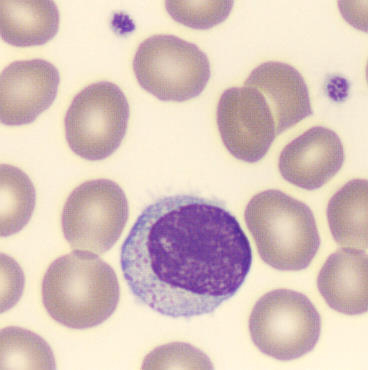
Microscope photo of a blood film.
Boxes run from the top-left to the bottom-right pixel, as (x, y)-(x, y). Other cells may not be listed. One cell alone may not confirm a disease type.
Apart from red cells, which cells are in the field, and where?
Large granular lymphocyte: (118, 188)-(255, 320)